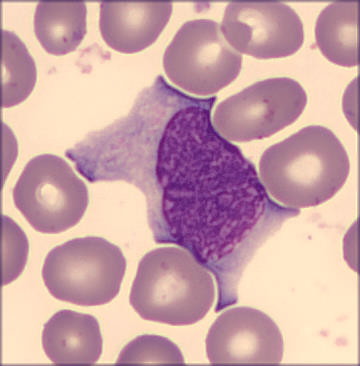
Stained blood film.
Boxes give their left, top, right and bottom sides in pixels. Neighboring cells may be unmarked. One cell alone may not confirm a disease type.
Hyperbasophilic/activated lymphocyte: left=70, top=80, right=273, bottom=277